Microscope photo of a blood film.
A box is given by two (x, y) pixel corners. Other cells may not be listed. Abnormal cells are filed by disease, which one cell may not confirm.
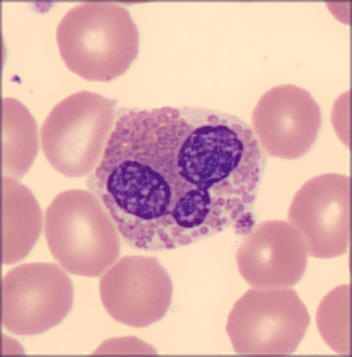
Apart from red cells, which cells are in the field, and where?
Eosinophil: (94, 101)-(265, 251)